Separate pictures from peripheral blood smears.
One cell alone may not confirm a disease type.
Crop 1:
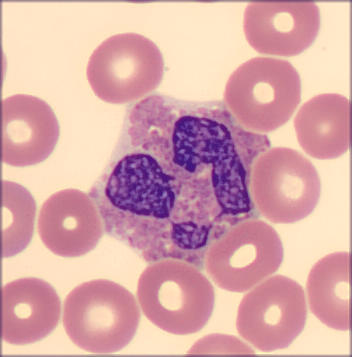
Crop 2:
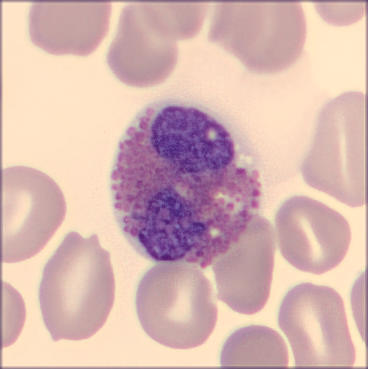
Crop 1: eosinophil
Crop 2: eosinophil